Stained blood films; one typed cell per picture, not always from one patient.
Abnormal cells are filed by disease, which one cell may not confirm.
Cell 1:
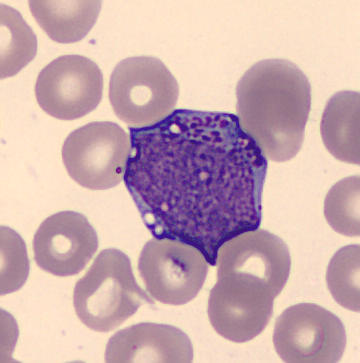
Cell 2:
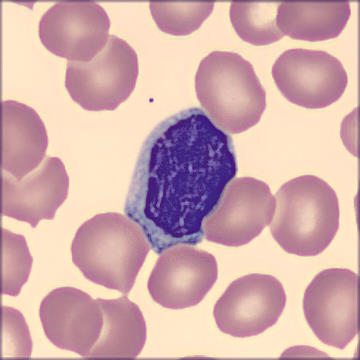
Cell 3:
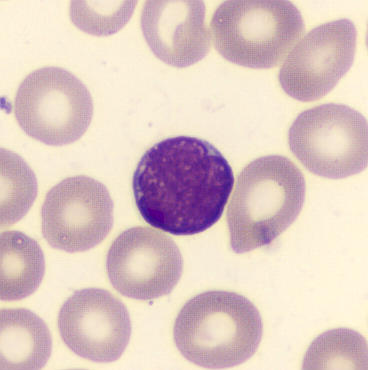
Cell 1: myeloblast
Cell 2: chronic lymphocytic leukemia cell
Cell 3: mantle cell lymphoma cell